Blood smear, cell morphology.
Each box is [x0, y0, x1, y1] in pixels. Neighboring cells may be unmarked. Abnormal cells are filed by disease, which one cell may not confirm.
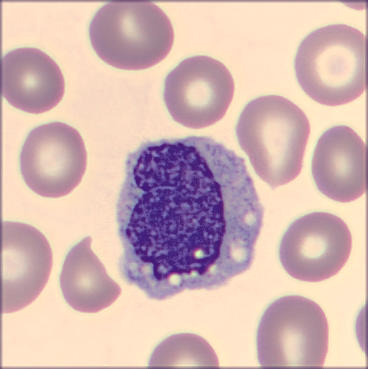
Monocyte: [112, 134, 264, 299]